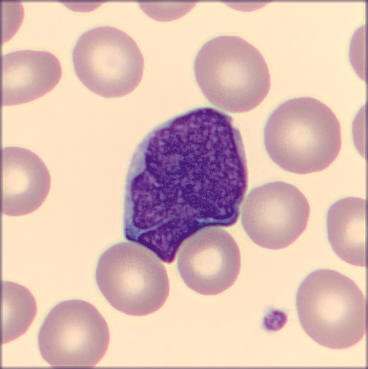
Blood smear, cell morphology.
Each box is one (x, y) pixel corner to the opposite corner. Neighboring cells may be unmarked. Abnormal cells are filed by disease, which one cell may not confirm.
(122, 104) to (249, 262): lymphoblast